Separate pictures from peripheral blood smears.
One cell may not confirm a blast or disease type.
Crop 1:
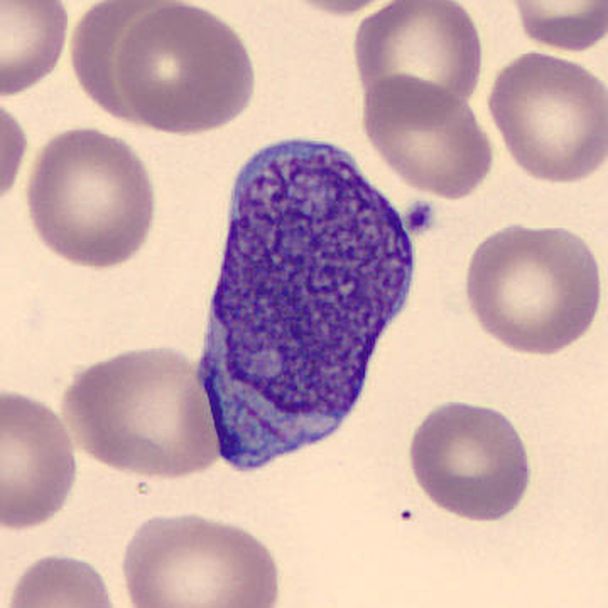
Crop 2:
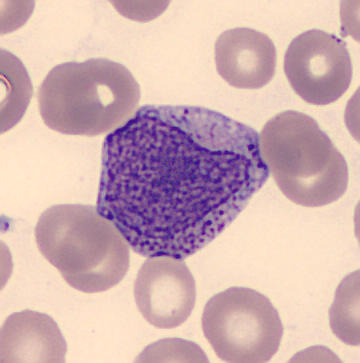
Crop 1: myeloblast
Crop 2: promyelocyte